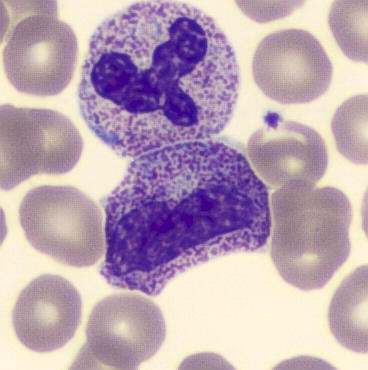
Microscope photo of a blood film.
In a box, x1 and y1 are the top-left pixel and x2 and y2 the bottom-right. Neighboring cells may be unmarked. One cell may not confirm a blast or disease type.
Metamyelocyte: x1=96 y1=133 x2=270 y2=296